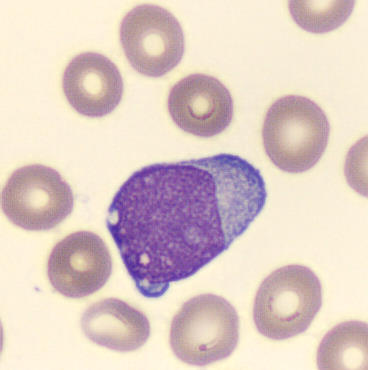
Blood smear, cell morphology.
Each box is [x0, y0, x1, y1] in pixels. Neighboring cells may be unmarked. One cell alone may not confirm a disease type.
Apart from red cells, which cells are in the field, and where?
Undifferentiated blast: [102, 154, 270, 299]